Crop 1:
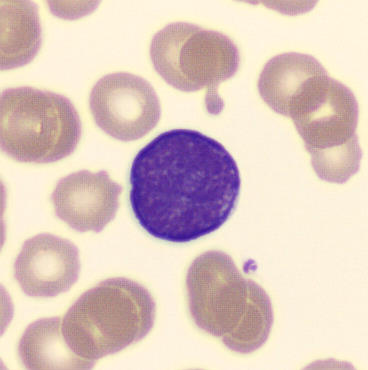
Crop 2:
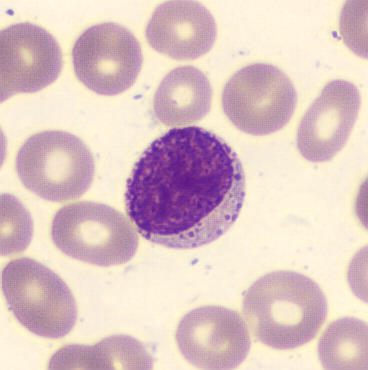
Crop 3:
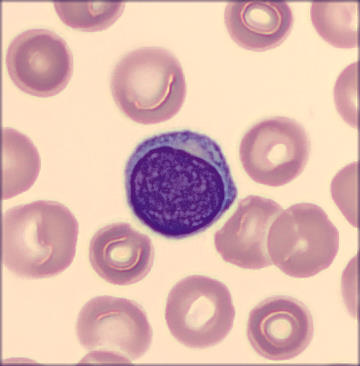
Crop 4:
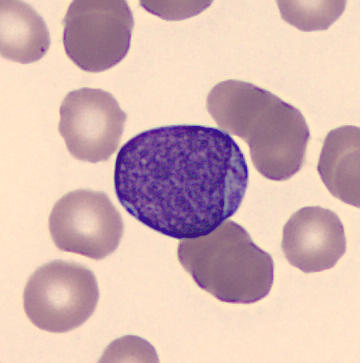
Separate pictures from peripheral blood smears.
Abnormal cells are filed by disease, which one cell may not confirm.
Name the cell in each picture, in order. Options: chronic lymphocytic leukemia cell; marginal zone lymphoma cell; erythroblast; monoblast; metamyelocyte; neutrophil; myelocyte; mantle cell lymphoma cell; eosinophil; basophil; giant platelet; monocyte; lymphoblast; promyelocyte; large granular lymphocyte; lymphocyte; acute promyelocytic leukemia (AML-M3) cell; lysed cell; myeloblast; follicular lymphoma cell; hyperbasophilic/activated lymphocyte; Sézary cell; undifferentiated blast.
Crop 1: mantle cell lymphoma cell
Crop 2: large granular lymphocyte
Crop 3: lymphocyte
Crop 4: myeloblast